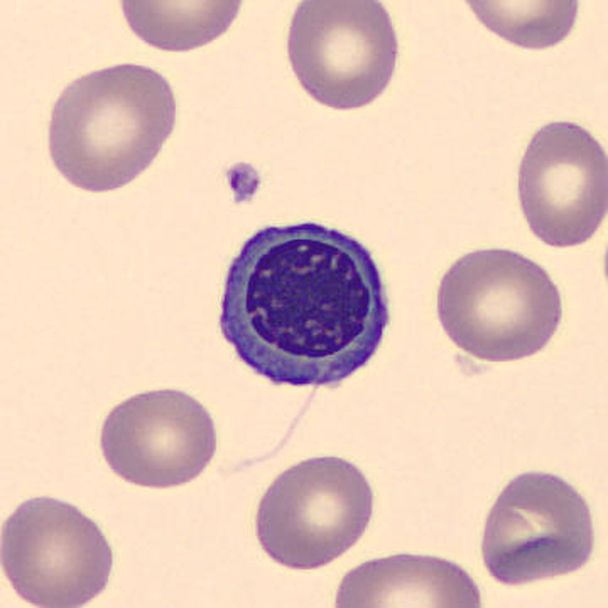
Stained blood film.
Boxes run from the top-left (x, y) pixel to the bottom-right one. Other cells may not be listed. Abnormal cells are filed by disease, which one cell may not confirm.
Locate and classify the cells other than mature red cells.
Erythroblast: (219, 219) to (391, 389)